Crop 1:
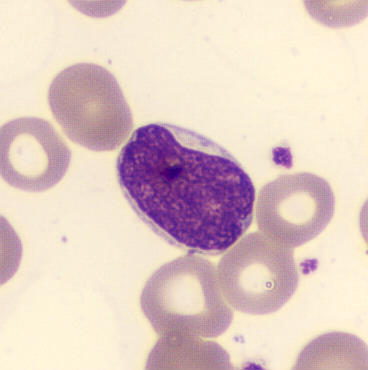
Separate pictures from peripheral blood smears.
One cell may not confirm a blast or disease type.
Myeloblast.
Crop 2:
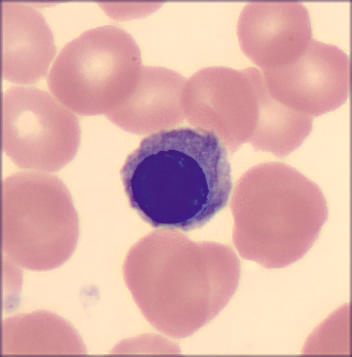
Erythroblast.
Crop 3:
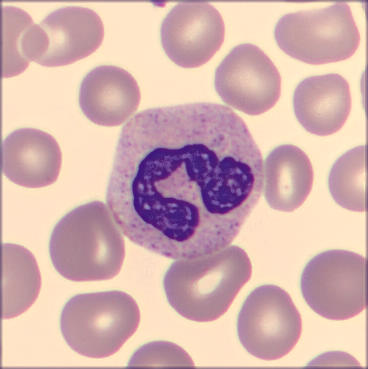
Neutrophil.
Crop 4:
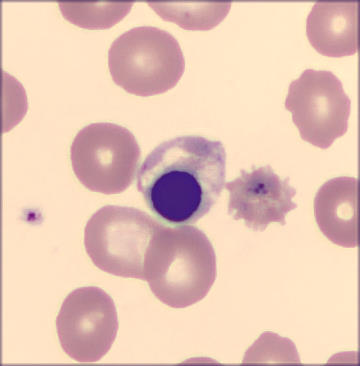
Erythroblast.